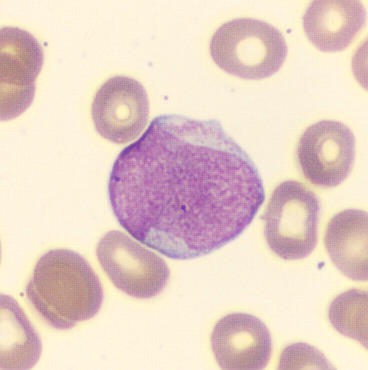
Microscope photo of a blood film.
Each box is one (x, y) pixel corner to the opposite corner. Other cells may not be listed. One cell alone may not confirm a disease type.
(105, 112) to (268, 262): acute promyelocytic leukemia (AML-M3) cell